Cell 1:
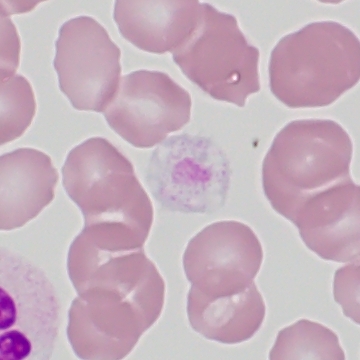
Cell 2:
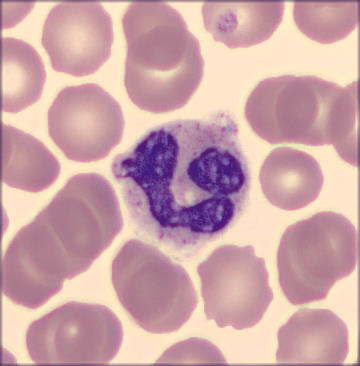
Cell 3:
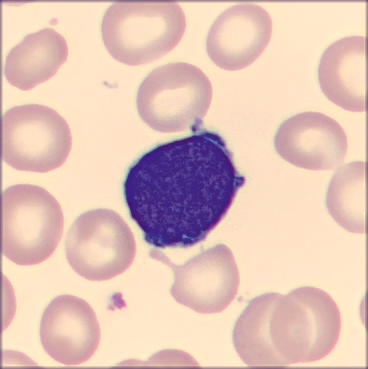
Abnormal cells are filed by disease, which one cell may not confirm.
Separate pictures from peripheral blood smears.
Cell 1: giant platelet
Cell 2: neutrophil
Cell 3: Sézary cell